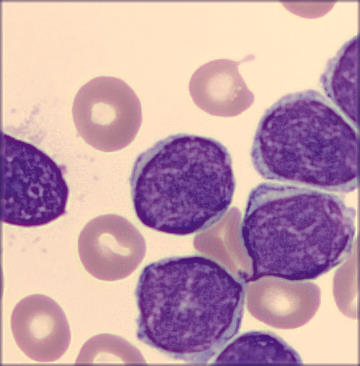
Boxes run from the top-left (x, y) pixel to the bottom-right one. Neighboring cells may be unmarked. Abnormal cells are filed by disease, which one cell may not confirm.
Microscope photo of a blood film.
5 cells are marked: chronic lymphocytic leukemia cell (5).
(128, 132) to (237, 236): chronic lymphocytic leukemia cell
(132, 250) to (243, 361): chronic lymphocytic leukemia cell
(199, 331) to (309, 366): chronic lymphocytic leukemia cell
(239, 181) to (354, 281): chronic lymphocytic leukemia cell
(250, 89) to (356, 193): chronic lymphocytic leukemia cell